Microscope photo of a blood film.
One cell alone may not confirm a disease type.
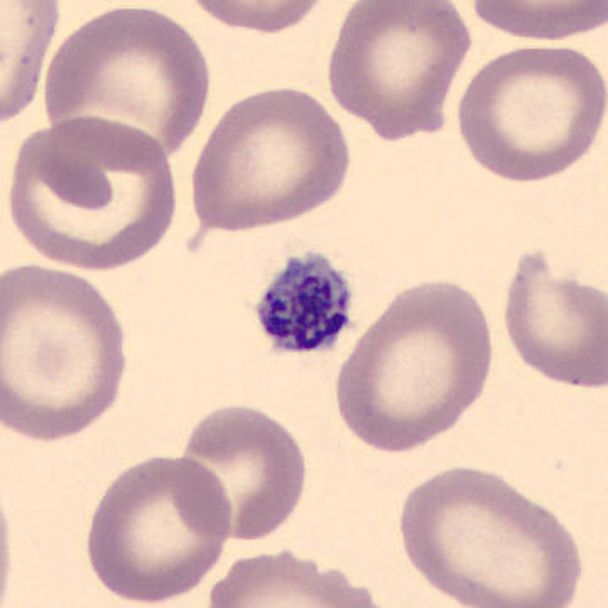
Giant platelet.